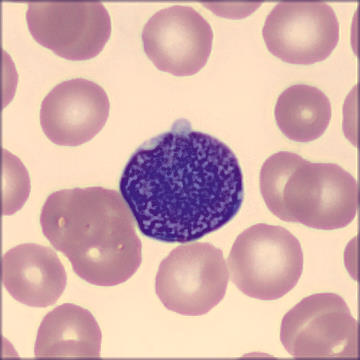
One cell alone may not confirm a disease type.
Blood smear, cell morphology.
This is an undifferentiated blast.